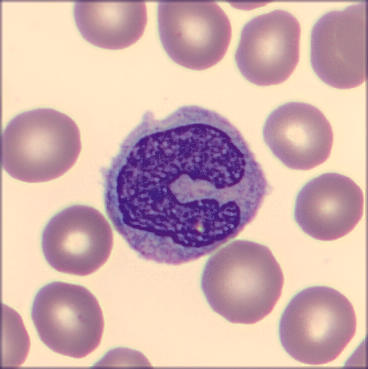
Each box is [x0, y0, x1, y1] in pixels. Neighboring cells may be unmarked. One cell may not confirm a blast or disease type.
Microscope photo of a blood film.
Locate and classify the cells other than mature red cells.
Monocyte: [101, 105, 268, 266]